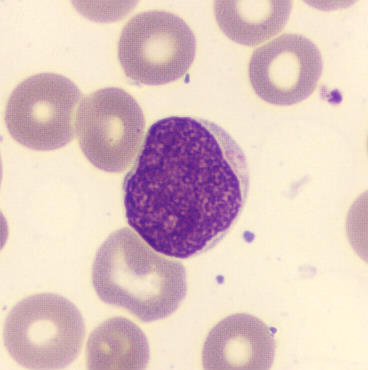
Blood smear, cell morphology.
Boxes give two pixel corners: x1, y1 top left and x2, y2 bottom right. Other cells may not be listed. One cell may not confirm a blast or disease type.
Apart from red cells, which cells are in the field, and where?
Myeloblast: x1=121 y1=115 x2=251 y2=260